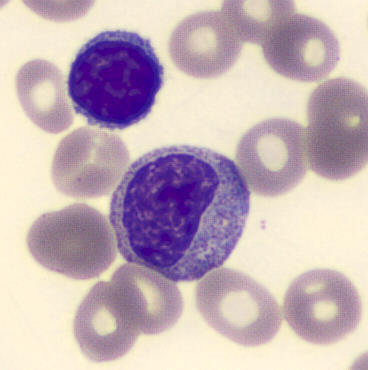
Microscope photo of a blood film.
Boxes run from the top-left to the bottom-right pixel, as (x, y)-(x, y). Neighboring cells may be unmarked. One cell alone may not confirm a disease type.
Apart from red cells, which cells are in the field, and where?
Lymphocyte: (66, 25)-(166, 131)
Myelocyte: (106, 141)-(250, 284)